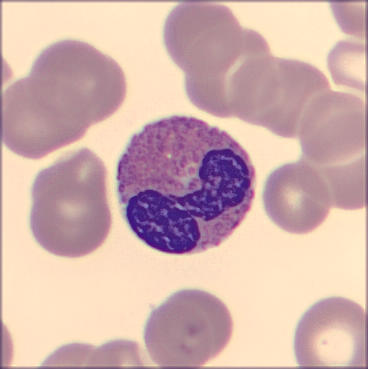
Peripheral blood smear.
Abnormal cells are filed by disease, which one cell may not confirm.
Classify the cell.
Eosinophil.